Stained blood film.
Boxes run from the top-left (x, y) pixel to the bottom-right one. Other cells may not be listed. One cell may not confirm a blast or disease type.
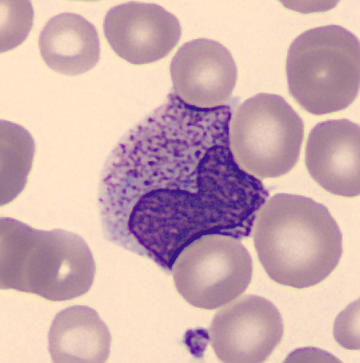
Metamyelocyte: (94, 91) to (268, 275)